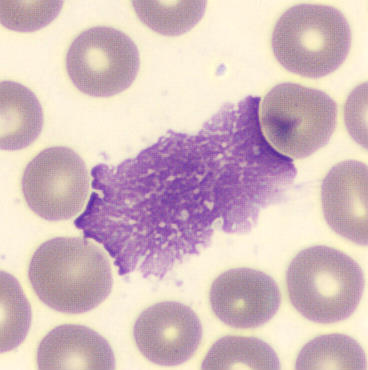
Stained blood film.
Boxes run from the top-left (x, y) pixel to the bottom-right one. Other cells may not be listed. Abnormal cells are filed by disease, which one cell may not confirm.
Lysed cell: (78, 100) to (296, 291)